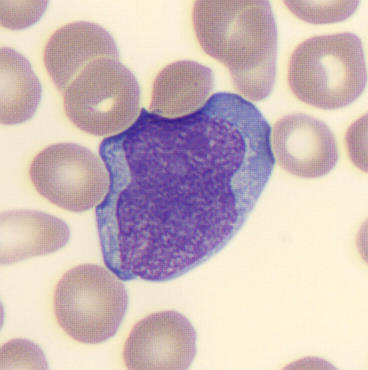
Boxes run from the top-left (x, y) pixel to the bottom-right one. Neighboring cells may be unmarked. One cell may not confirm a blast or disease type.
Microscope photo of a blood film.
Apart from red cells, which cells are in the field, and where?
Undifferentiated blast: (89, 90) to (276, 289)